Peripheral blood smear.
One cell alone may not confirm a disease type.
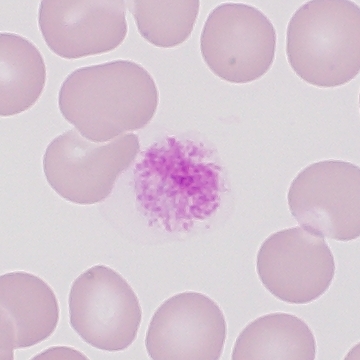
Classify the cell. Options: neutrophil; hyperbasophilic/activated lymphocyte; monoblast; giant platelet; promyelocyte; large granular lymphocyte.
The cell is a giant platelet.